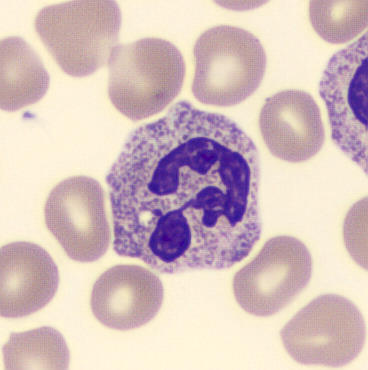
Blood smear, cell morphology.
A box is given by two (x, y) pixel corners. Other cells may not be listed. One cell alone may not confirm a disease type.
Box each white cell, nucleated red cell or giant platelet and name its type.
Neutrophil: (102, 100)-(265, 277)